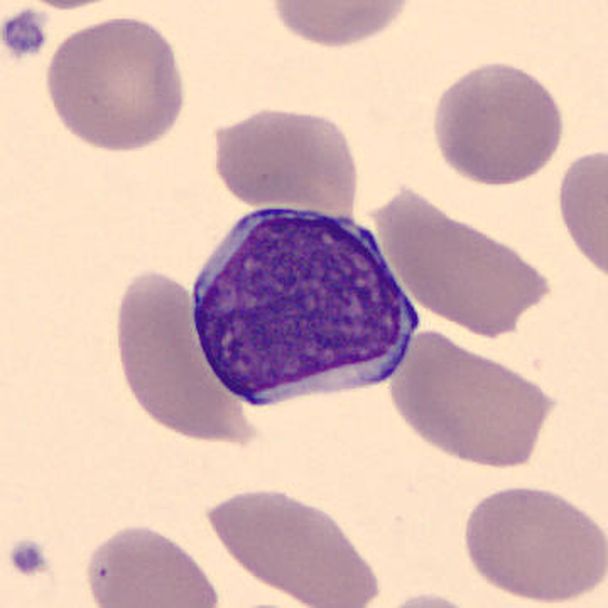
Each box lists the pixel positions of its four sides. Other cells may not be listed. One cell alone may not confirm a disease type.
Blood smear, cell morphology.
Marginal zone lymphoma cell: left=189, top=202, right=416, bottom=408